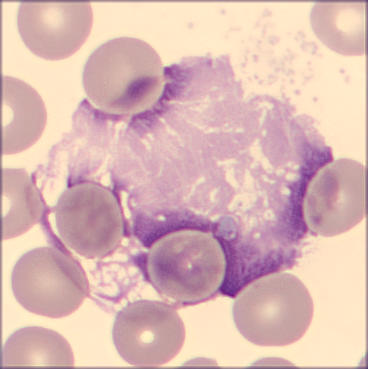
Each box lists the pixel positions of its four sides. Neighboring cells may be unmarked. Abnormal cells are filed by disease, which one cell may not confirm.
Stained blood film.
left=83, top=56, right=316, bottom=306: lysed cell